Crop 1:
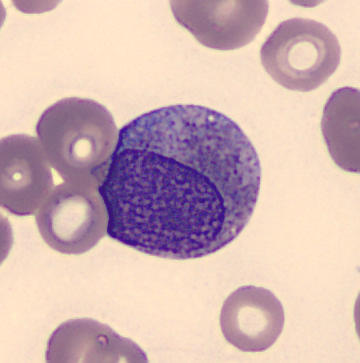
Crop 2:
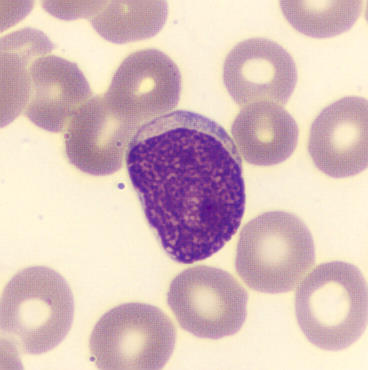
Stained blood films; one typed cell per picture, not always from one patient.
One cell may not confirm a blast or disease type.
Crop 1: promyelocyte
Crop 2: myeloblast or undifferentiated blast (labeled differently on repeated readings)